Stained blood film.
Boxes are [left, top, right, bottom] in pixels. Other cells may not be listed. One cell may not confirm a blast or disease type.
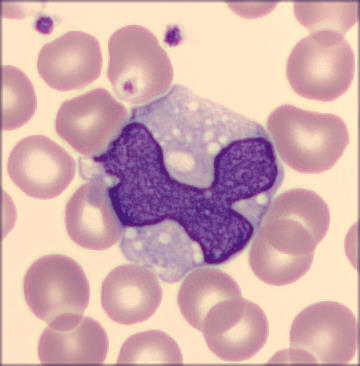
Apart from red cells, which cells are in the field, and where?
Monocyte: [87, 83, 280, 282]